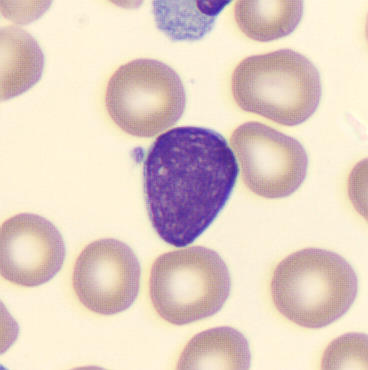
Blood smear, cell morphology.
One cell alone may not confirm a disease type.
This is a lymphoblast.